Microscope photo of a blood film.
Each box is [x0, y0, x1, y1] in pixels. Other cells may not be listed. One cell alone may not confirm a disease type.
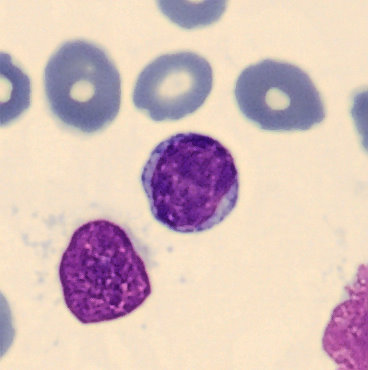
Chronic lymphocytic leukemia cell: [56, 216, 153, 324]
Chronic lymphocytic leukemia cell: [139, 127, 242, 234]
Chronic lymphocytic leukemia cell: [319, 249, 368, 370]
3 cells are marked: chronic lymphocytic leukemia cell (3).